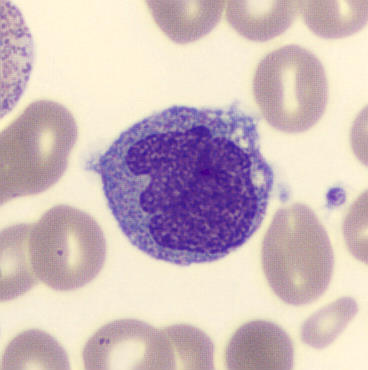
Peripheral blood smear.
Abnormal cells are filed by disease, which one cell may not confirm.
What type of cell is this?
Monocyte.